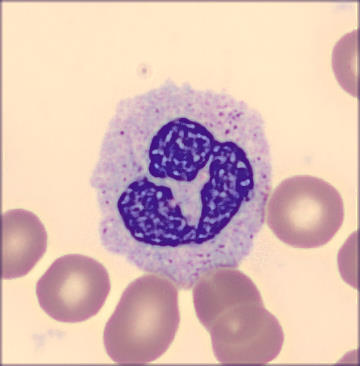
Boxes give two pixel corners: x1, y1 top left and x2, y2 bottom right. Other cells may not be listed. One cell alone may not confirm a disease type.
Microscope photo of a blood film.
x1=92 y1=80 x2=270 y2=291: neutrophil